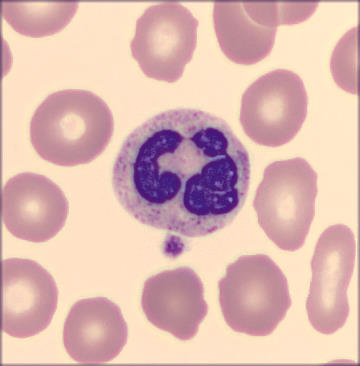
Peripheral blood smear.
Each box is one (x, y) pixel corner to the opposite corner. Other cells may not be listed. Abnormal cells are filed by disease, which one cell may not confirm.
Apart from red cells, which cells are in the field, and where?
Neutrophil: (111, 104) to (251, 239)